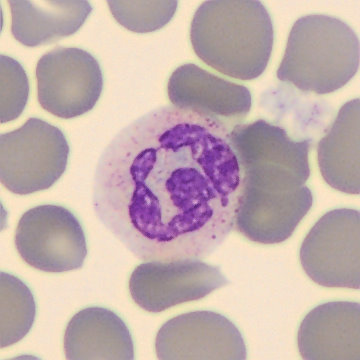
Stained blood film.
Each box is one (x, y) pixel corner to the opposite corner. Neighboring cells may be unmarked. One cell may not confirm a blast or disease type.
Neutrophil: (90, 104) to (248, 265)